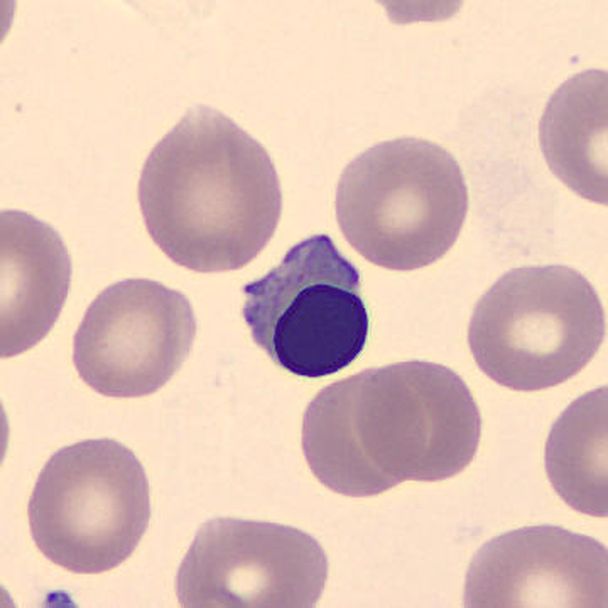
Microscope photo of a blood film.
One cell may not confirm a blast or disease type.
Cell type: erythroblast.